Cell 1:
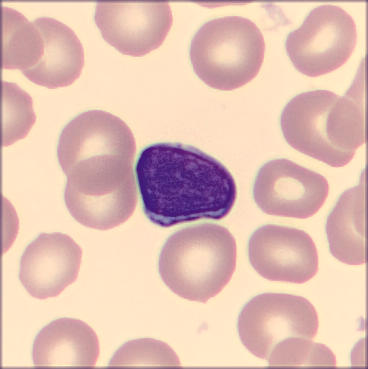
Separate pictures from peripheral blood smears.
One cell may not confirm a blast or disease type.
Lymphocyte.
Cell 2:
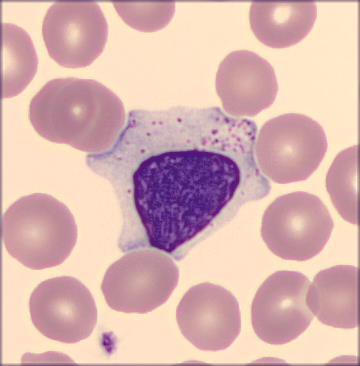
Large granular lymphocyte.